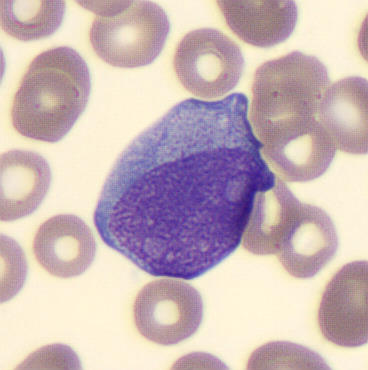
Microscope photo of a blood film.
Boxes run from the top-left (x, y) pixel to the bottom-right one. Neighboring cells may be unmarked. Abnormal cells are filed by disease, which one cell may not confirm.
(91, 91) to (271, 284): myeloblast